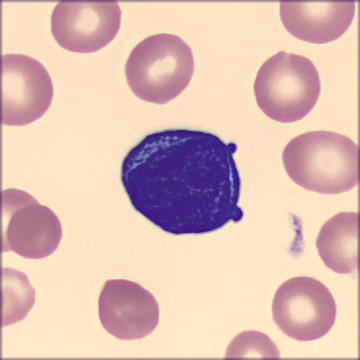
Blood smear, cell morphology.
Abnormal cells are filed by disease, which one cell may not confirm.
Acute promyelocytic leukemia (AML-M3) cell.